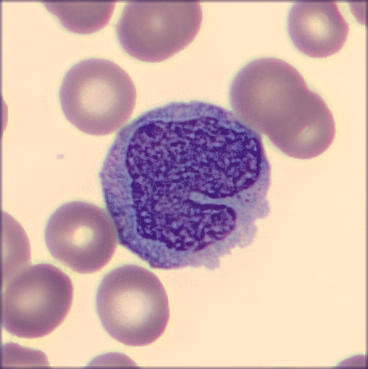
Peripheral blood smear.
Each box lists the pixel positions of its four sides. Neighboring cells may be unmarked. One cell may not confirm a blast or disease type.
left=96, top=99, right=272, bottom=271: monocyte